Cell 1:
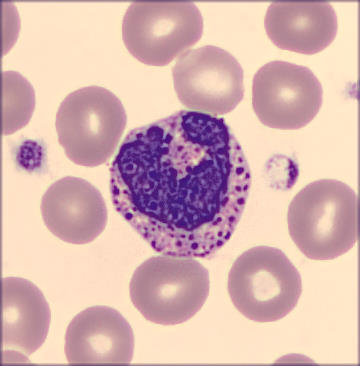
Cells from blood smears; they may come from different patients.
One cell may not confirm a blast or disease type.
Basophil.
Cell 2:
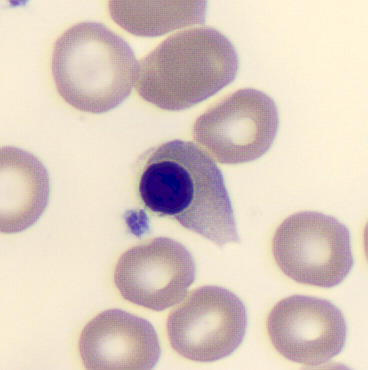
Erythroblast.
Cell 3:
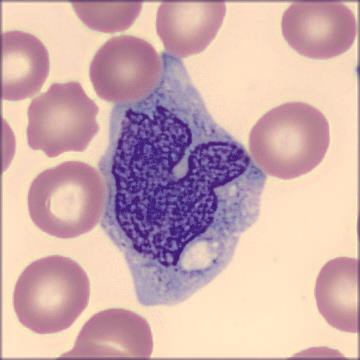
Monocyte.
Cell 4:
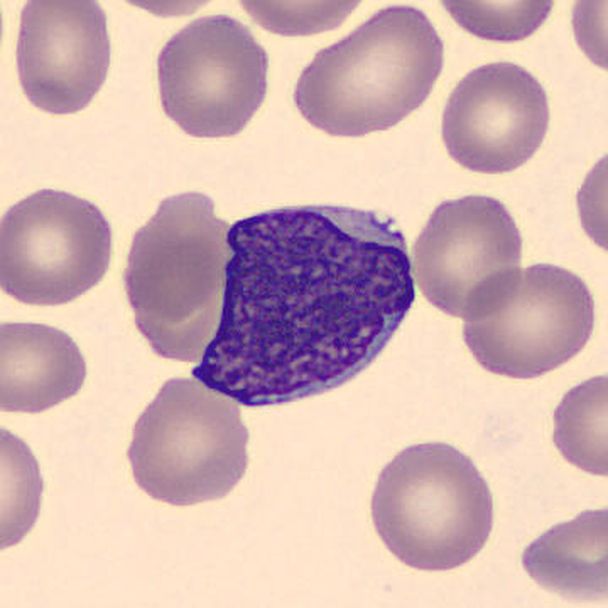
Undifferentiated blast.
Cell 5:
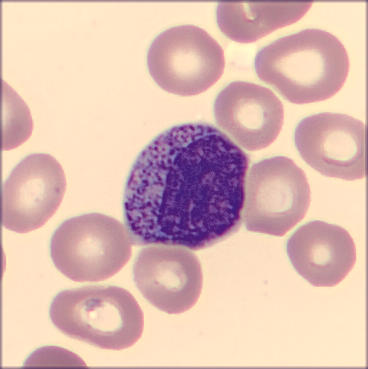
Myelocyte.
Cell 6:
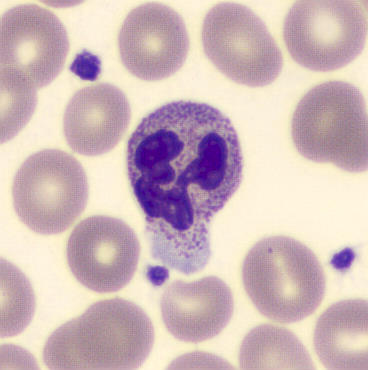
Neutrophil.